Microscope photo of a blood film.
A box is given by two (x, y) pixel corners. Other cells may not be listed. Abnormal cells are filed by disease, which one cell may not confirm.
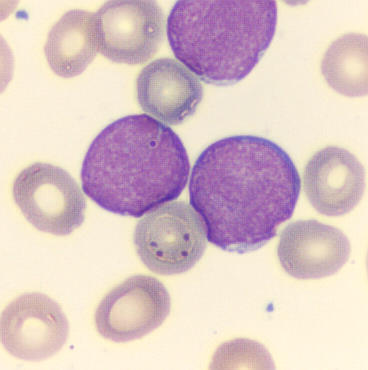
Lymphoblast: (78, 111)-(190, 218)
Lymphoblast: (165, 0)-(282, 86)
Lymphoblast: (188, 134)-(300, 254)
3 cells are marked: lymphoblast (3).